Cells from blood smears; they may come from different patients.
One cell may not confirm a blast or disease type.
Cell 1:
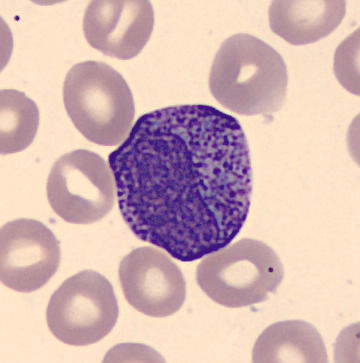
Promyelocyte.
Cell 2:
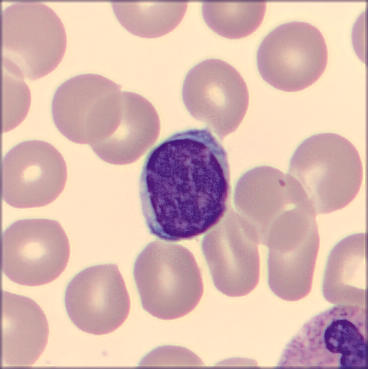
Chronic lymphocytic leukemia cell.
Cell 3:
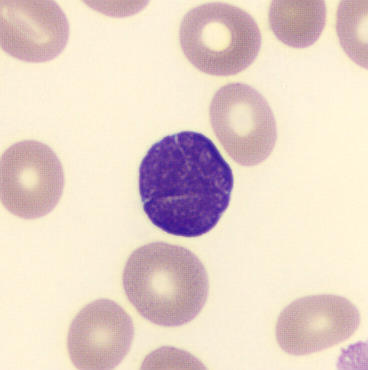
Mantle cell lymphoma cell.